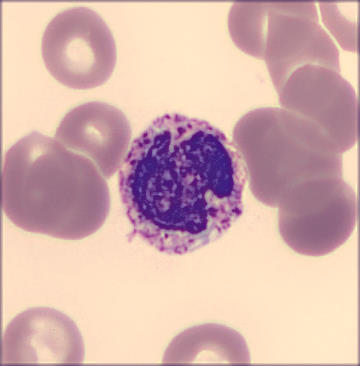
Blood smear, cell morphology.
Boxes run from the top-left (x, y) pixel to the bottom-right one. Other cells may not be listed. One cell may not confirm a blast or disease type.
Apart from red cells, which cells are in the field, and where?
Basophil: (118, 111) to (246, 257)